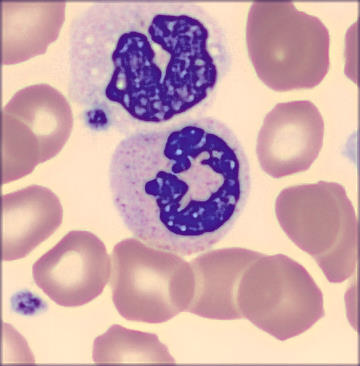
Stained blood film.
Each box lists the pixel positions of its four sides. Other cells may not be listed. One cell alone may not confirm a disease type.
Neutrophil: left=76, top=0, right=226, bottom=129
Neutrophil: left=106, top=116, right=250, bottom=258